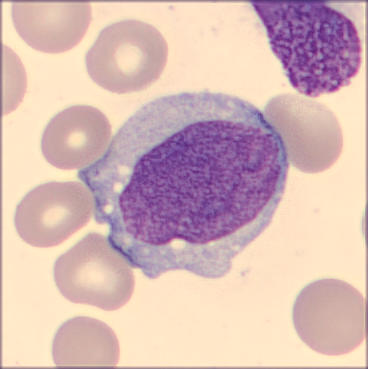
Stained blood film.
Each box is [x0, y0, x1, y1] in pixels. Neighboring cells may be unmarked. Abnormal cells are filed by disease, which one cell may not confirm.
Monoblast: [82, 88, 288, 282]